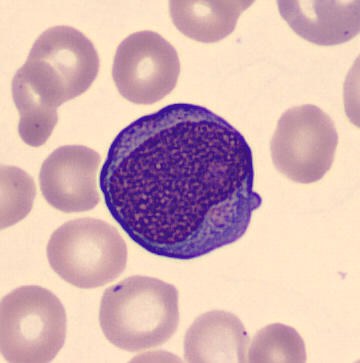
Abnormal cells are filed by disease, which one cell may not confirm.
Blood smear, cell morphology.
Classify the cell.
The cell is a myeloblast.